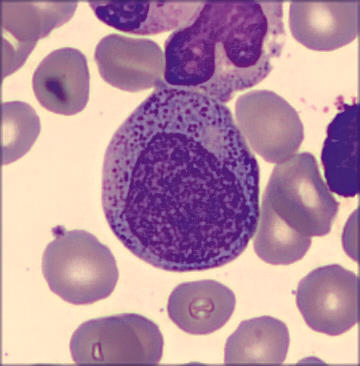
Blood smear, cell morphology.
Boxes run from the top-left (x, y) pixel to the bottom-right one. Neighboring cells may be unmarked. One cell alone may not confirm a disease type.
Promyelocyte: (97, 85) to (260, 274)
Neutrophil: (163, 0) to (286, 104)